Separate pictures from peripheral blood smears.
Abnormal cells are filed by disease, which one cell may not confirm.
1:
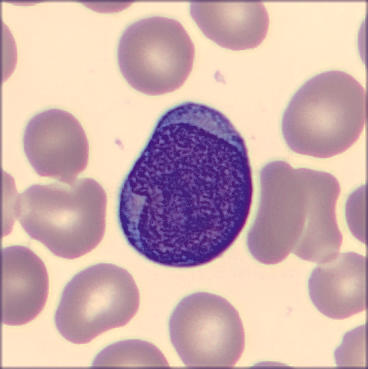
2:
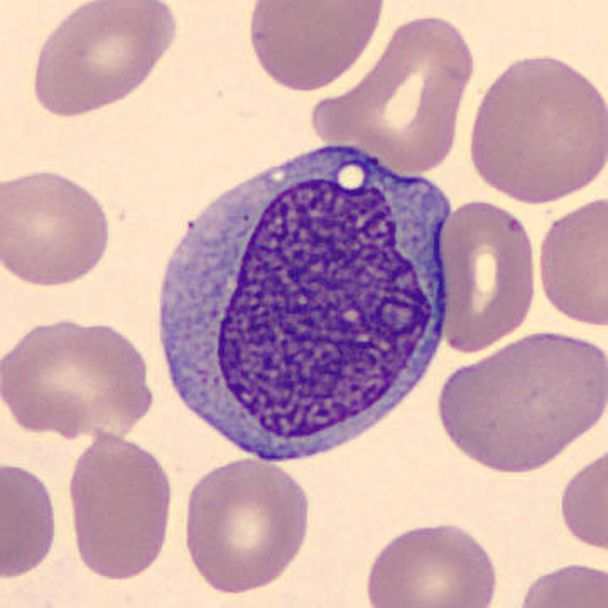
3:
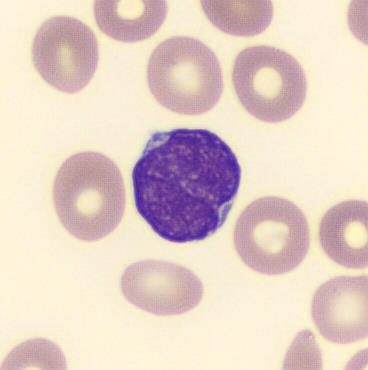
1: myeloblast
2: monocyte
3: mantle cell lymphoma cell